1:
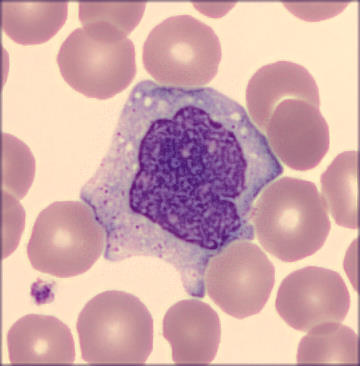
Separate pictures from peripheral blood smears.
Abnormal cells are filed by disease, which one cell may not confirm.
Monocyte.
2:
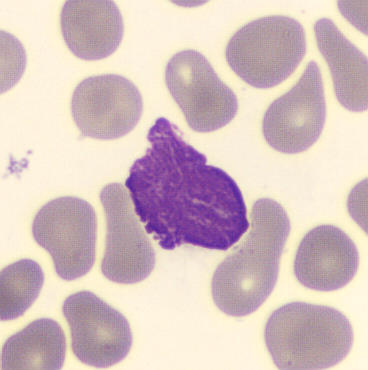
Lysed cell.
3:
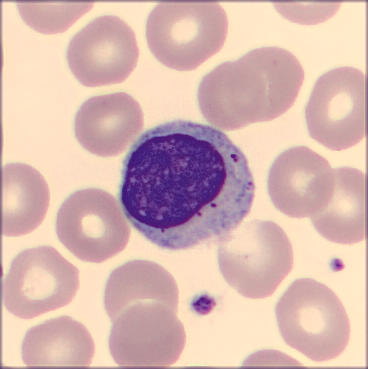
Large granular lymphocyte.
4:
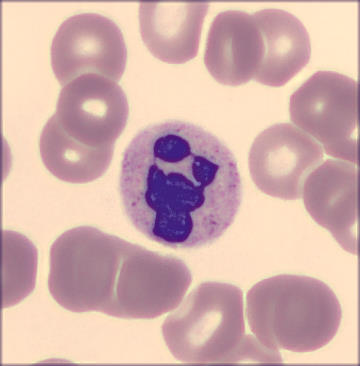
Neutrophil.
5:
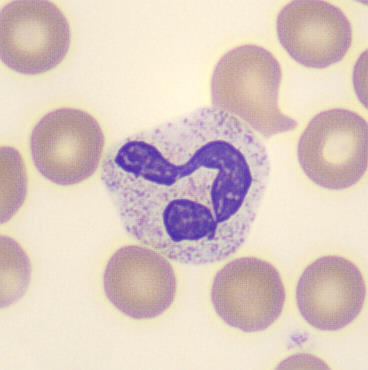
Neutrophil.
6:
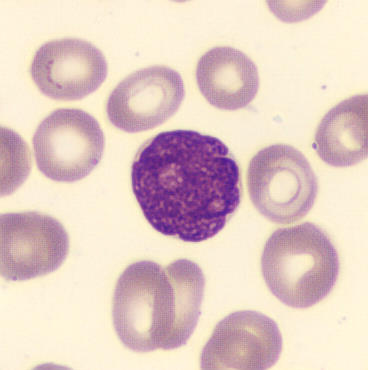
Lymphoblast.